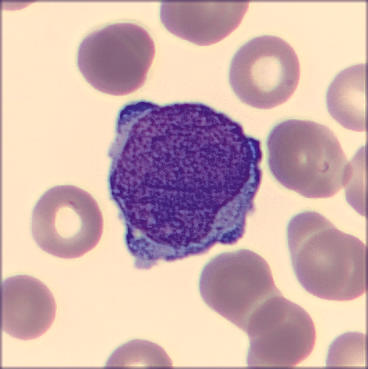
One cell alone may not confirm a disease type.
Blood smear, cell morphology.
The cell is an acute promyelocytic leukemia (AML-M3) cell.